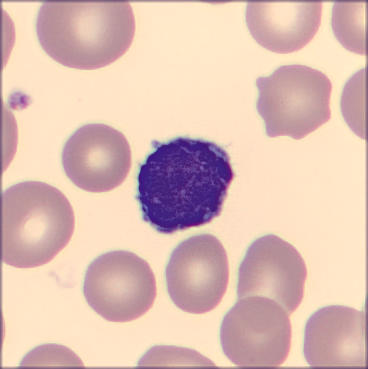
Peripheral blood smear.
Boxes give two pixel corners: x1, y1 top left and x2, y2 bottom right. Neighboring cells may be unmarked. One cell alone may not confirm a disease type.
Lymphocyte: x1=134 y1=134 x2=232 y2=234